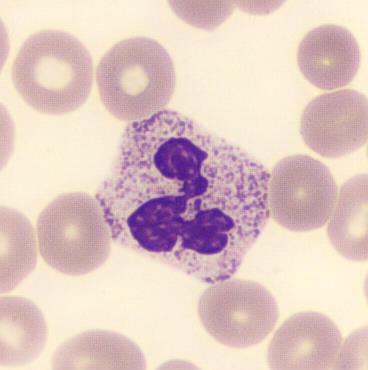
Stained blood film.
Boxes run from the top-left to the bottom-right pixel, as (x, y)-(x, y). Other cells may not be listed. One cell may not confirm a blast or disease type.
(93, 106)-(272, 283): neutrophil